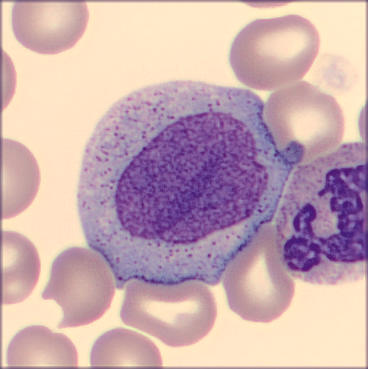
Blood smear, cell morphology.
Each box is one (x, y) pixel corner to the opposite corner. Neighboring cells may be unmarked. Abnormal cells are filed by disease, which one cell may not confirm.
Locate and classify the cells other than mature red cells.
Monocyte: (74, 75) to (288, 289)
Neutrophil: (272, 140) to (366, 288)